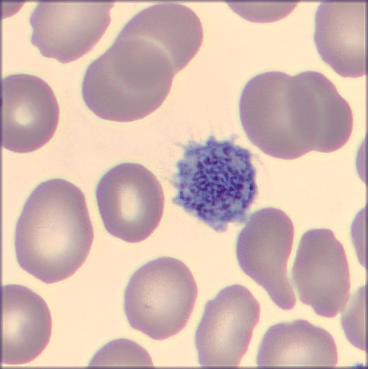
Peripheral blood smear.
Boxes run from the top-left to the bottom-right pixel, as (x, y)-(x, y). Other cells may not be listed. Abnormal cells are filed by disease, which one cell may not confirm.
Giant platelet: (170, 135)-(258, 231)